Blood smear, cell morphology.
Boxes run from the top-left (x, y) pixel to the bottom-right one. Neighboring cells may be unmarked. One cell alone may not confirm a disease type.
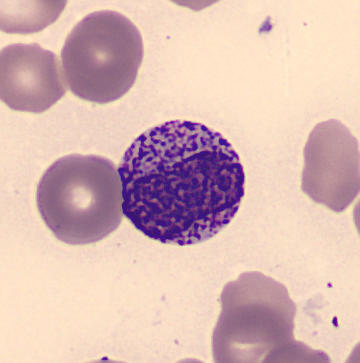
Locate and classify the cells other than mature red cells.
Myelocyte: (118, 116) to (247, 247)